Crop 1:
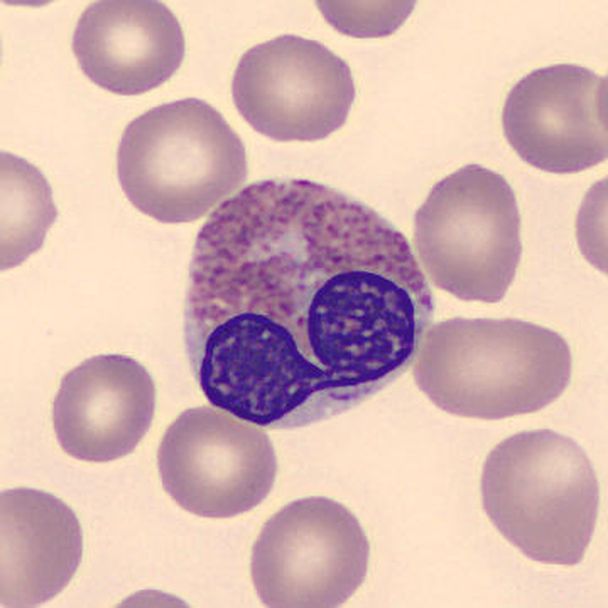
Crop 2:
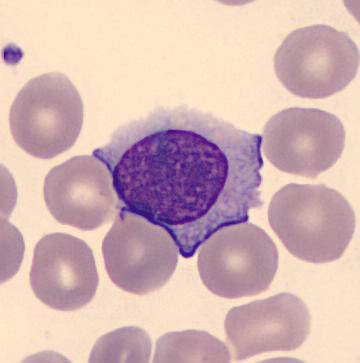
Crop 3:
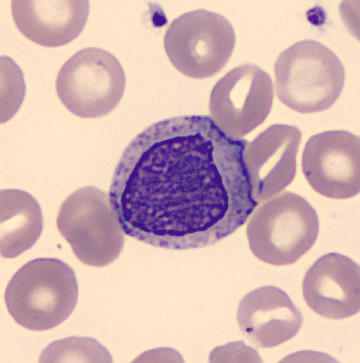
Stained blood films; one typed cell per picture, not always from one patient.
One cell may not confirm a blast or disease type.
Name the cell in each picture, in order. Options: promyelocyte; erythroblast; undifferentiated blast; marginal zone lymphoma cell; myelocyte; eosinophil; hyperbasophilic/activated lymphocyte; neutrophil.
Crop 1: eosinophil
Crop 2: hyperbasophilic/activated lymphocyte
Crop 3: myelocyte